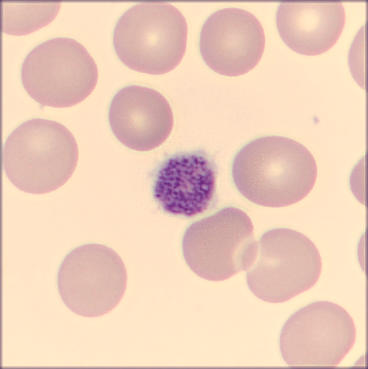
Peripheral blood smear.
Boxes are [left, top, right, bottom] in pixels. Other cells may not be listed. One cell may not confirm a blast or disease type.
Giant platelet: [150, 153, 217, 217]